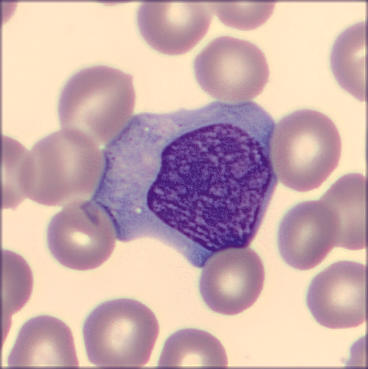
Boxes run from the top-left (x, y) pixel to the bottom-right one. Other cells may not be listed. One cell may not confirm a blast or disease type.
Peripheral blood smear.
Hyperbasophilic/activated lymphocyte: (89, 99) to (280, 269)